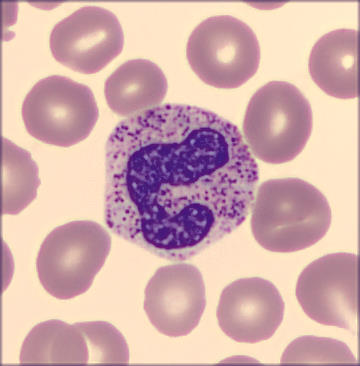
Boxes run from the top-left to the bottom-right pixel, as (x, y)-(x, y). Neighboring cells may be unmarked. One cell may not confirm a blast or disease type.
Peripheral blood smear.
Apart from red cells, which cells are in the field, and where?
Neutrophil: (102, 99)-(258, 260)